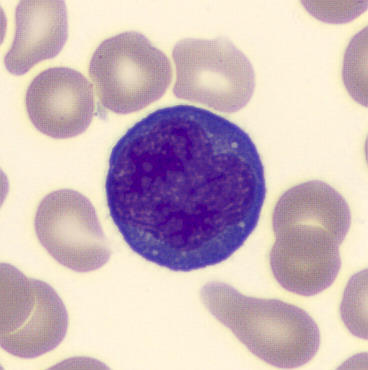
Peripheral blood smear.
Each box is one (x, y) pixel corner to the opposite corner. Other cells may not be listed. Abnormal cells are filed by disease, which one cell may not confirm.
(102, 103) to (269, 274): hyperbasophilic/activated lymphocyte